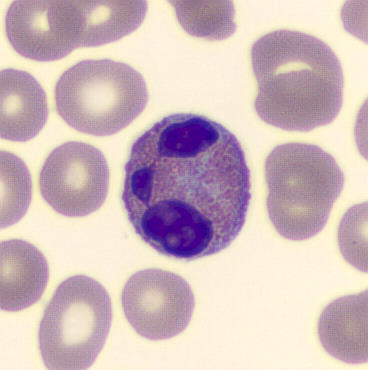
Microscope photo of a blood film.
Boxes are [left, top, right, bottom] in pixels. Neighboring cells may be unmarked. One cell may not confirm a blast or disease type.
Eosinophil: [119, 107, 255, 261]